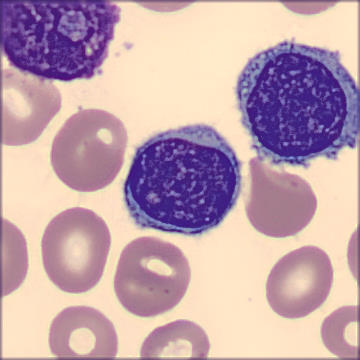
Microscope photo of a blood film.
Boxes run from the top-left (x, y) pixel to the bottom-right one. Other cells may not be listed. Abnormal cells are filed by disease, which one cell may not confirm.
Lymphocyte: (123, 120) to (244, 236)
Lymphocyte: (233, 39) to (360, 166)